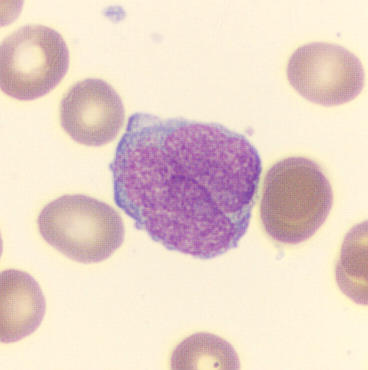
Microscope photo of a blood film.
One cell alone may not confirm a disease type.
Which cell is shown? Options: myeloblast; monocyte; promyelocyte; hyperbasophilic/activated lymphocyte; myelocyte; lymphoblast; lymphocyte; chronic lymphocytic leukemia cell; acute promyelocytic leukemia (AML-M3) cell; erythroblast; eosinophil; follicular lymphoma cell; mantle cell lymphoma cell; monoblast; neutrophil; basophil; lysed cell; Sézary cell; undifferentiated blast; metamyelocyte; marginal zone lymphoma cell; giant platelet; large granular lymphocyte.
This is an acute promyelocytic leukemia (AML-M3) cell.